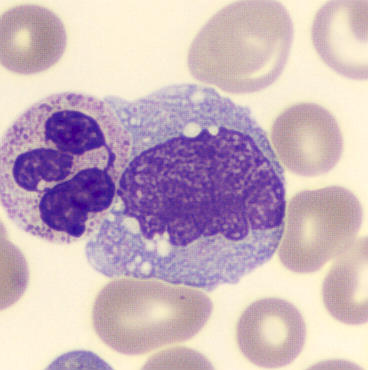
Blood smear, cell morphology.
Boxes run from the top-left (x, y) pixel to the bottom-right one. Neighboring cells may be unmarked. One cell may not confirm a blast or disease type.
Neutrophil: (0, 90) to (130, 247)
Monocyte: (84, 78) to (289, 295)